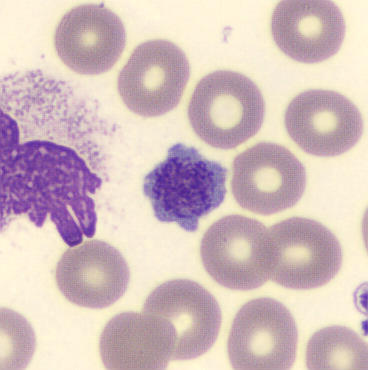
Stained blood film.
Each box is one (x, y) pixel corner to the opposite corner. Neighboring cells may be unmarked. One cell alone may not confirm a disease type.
(139, 141) to (230, 232): giant platelet